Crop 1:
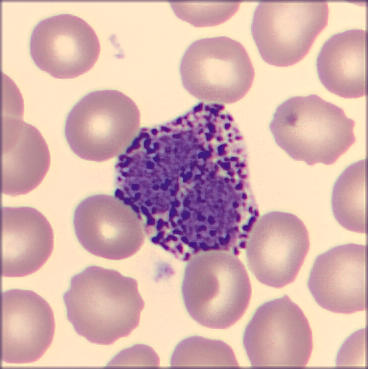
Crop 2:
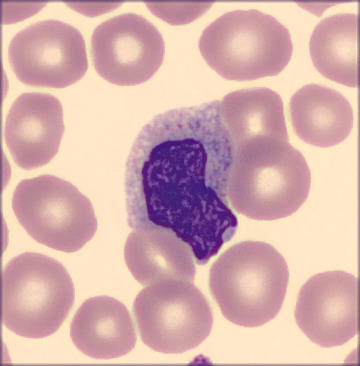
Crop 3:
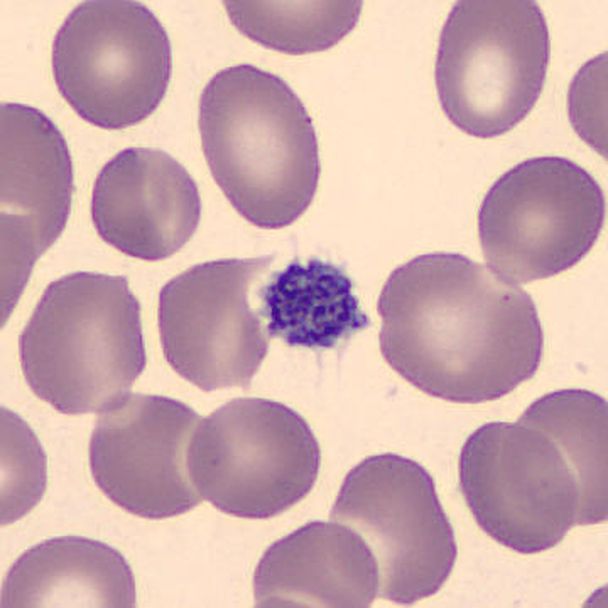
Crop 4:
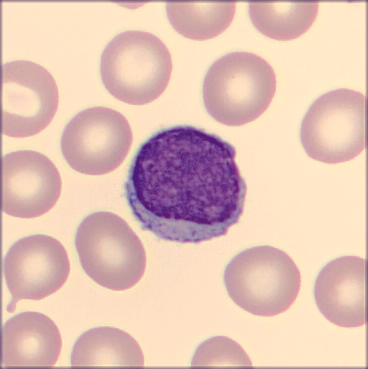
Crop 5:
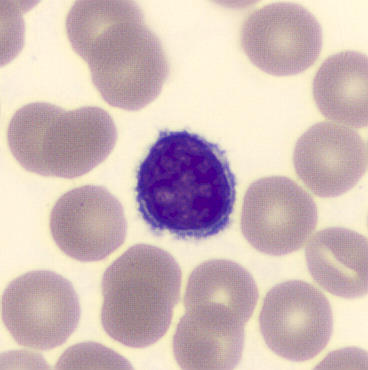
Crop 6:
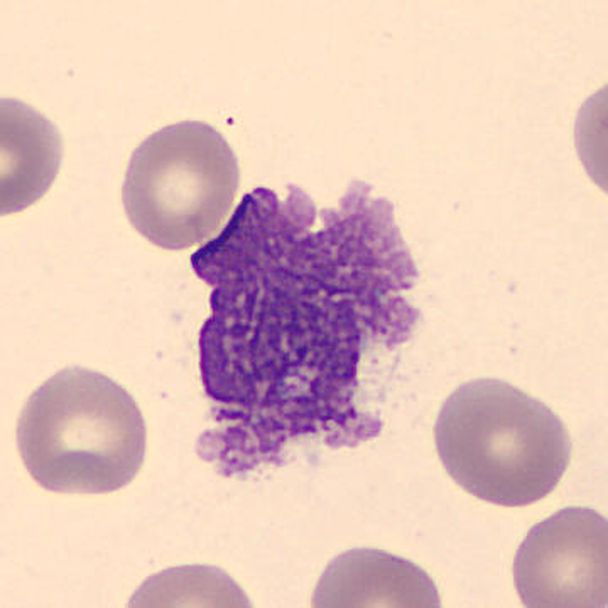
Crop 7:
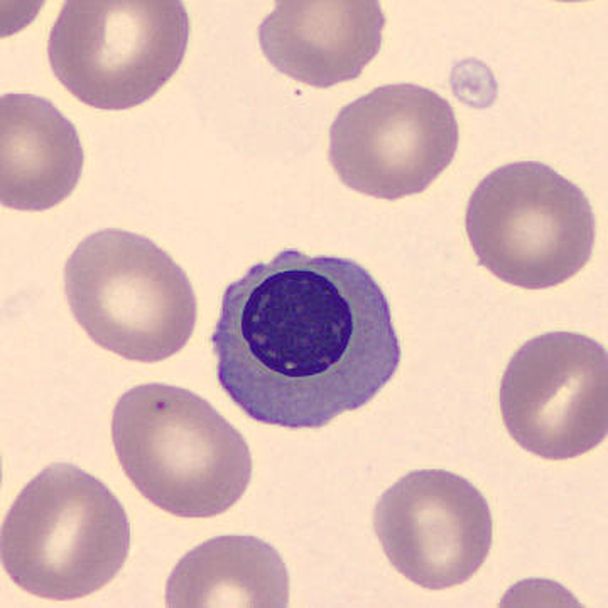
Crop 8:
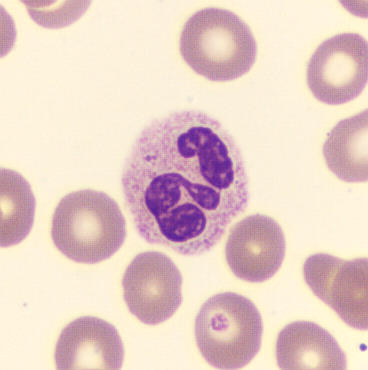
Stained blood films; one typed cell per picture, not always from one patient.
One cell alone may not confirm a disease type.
Crop 1: basophil
Crop 2: metamyelocyte
Crop 3: giant platelet
Crop 4: marginal zone lymphoma cell
Crop 5: lymphocyte
Crop 6: lysed cell
Crop 7: erythroblast
Crop 8: neutrophil